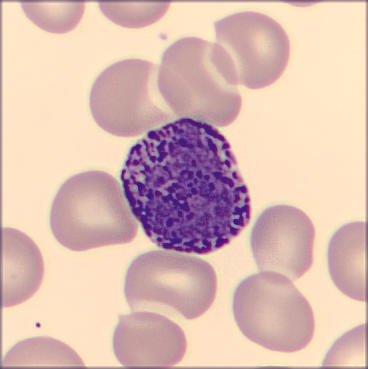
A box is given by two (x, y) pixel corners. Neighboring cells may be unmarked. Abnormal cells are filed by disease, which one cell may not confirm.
Microscope photo of a blood film.
Basophil: (119, 117)-(252, 257)